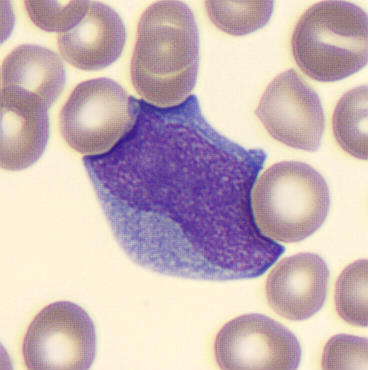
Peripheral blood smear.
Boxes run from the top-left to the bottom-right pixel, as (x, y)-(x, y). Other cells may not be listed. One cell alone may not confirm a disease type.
Myeloblast: (82, 88)-(285, 289)